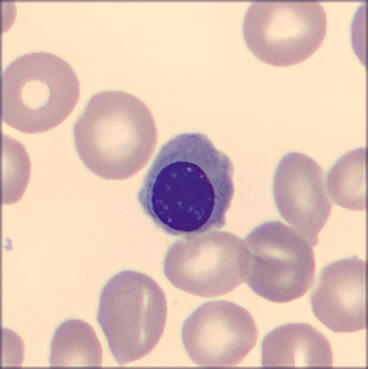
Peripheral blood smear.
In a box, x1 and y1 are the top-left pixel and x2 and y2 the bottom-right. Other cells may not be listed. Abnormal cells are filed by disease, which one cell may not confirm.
x1=139 y1=131 x2=234 y2=235: erythroblast